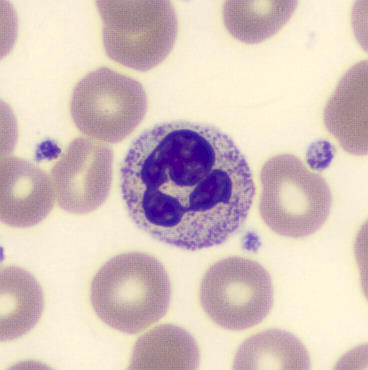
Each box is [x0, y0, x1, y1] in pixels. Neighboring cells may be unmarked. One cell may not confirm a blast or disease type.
Blood smear, cell morphology.
Neutrophil: [118, 117, 258, 253]